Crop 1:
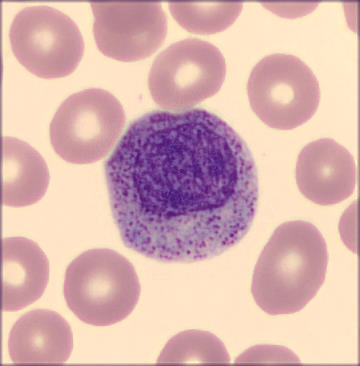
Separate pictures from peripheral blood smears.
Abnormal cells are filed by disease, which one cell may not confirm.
Myelocyte.
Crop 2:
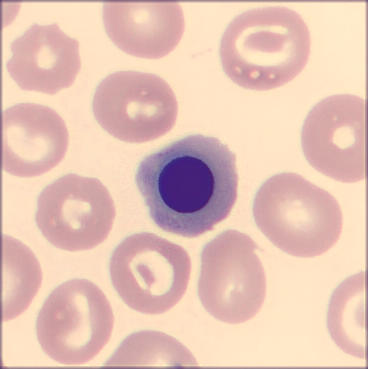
Erythroblast.
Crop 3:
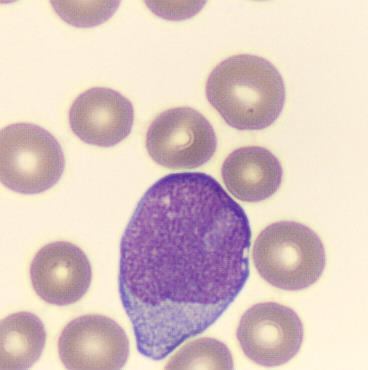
Undifferentiated blast.
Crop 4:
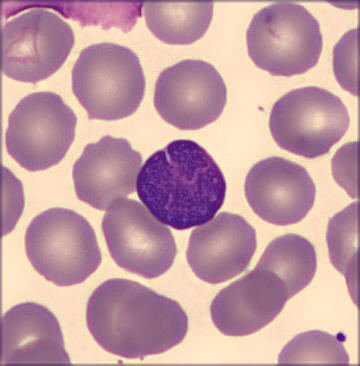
Follicular lymphoma cell.
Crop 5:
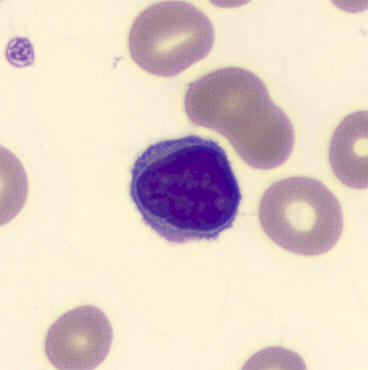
Lymphocyte.
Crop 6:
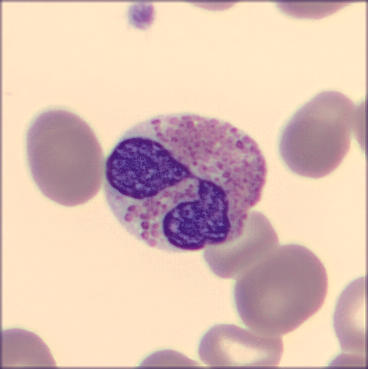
Eosinophil.